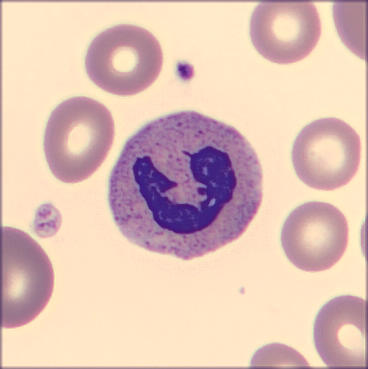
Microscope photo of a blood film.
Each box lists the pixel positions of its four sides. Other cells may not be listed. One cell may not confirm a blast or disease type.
left=106, top=109, right=264, bottom=261: neutrophil